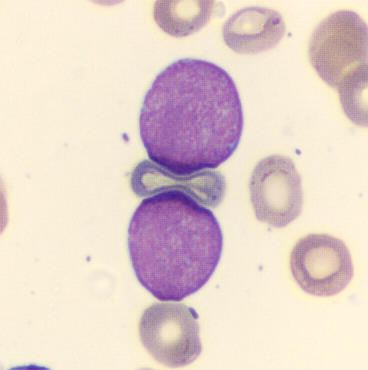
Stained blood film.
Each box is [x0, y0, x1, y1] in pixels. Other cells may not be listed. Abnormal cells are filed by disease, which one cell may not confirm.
Lymphoblast: [125, 188, 224, 301]
Lymphoblast: [135, 54, 246, 186]